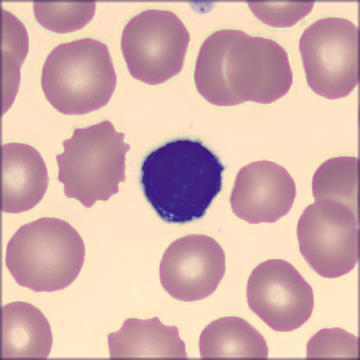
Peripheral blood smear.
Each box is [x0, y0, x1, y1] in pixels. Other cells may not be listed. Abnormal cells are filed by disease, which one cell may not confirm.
[139, 133, 225, 224]: chronic lymphocytic leukemia cell